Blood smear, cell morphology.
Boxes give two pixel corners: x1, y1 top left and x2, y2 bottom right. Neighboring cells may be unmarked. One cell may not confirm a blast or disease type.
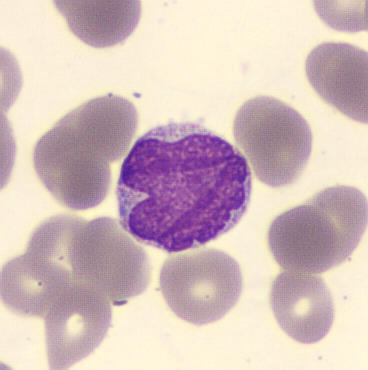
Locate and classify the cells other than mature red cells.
Undifferentiated blast: x1=112 y1=119 x2=251 y2=253